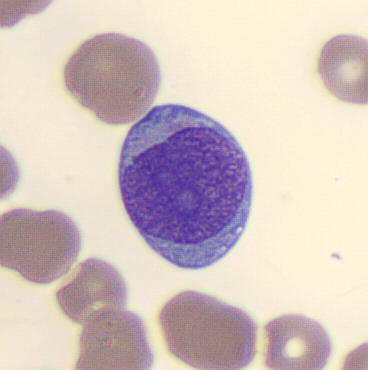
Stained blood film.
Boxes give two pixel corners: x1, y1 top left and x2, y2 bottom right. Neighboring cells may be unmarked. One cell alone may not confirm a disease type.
Myeloblast: x1=114 y1=101 x2=259 y2=272